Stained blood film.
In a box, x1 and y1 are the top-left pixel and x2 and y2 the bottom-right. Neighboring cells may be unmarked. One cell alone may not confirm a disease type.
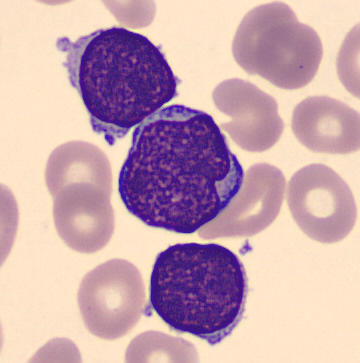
3 cells are marked: lymphoblast (3).
Lymphoblast: x1=65 y1=25 x2=179 y2=142
Lymphoblast: x1=115 y1=103 x2=242 y2=235
Lymphoblast: x1=147 y1=240 x2=249 y2=344